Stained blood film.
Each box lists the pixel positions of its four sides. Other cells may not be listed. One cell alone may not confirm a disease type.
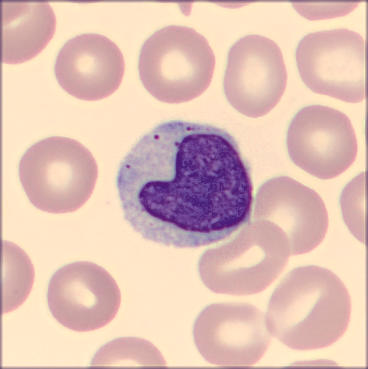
left=115, top=115, right=252, bottom=252: large granular lymphocyte